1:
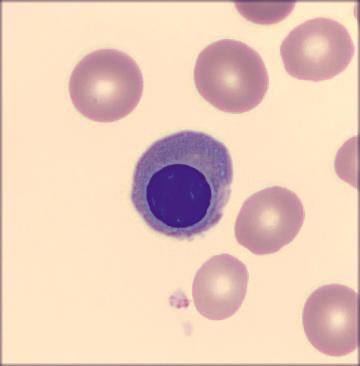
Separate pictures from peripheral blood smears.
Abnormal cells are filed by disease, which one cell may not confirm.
Erythroblast.
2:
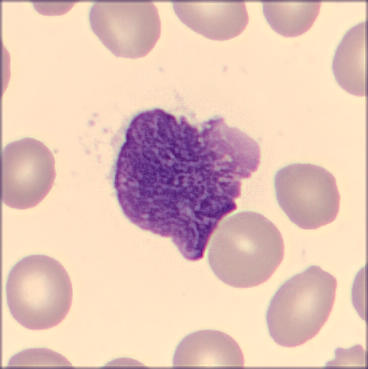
Lysed cell.